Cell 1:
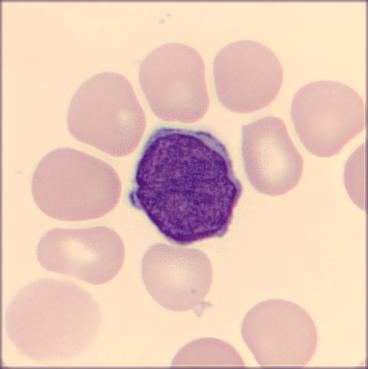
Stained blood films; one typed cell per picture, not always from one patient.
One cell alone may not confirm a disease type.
Sézary cell.
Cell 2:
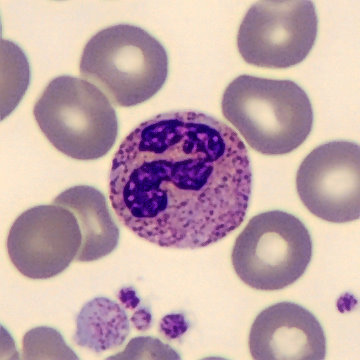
Neutrophil.
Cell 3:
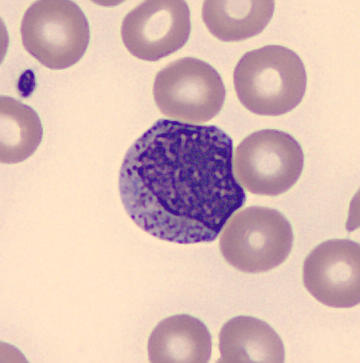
Myelocyte.
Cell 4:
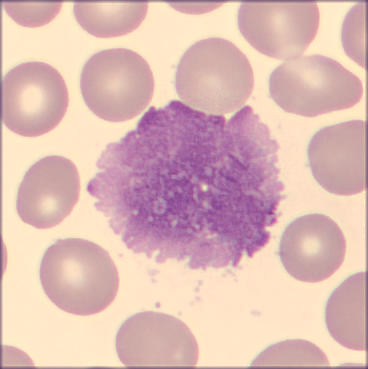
Lysed cell.